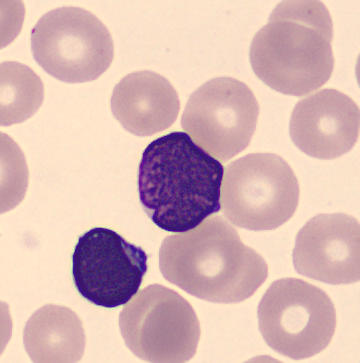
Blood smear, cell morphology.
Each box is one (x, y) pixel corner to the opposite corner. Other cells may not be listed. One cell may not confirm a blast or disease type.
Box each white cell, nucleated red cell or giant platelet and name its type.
Follicular lymphoma cell: (69, 225) to (148, 307)
Follicular lymphoma cell: (134, 131) to (223, 232)